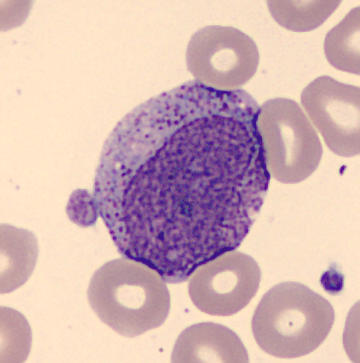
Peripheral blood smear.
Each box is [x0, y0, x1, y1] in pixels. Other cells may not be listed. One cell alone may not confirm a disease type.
Promyelocyte: [91, 74, 271, 284]